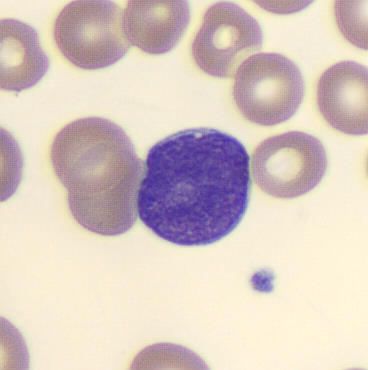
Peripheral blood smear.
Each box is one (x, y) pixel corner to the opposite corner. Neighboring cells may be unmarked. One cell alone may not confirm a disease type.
Undifferentiated blast: (131, 122) to (256, 249)